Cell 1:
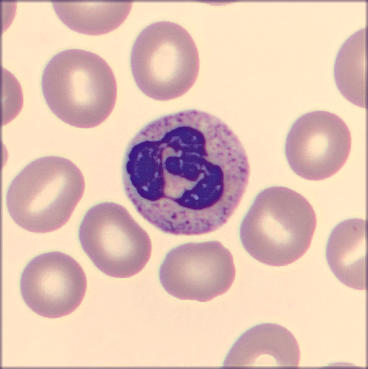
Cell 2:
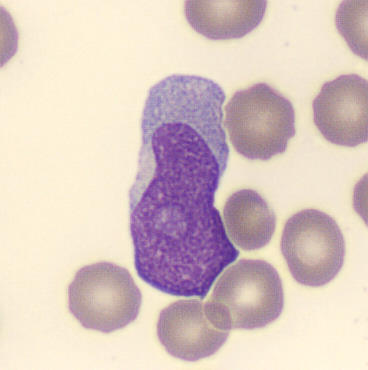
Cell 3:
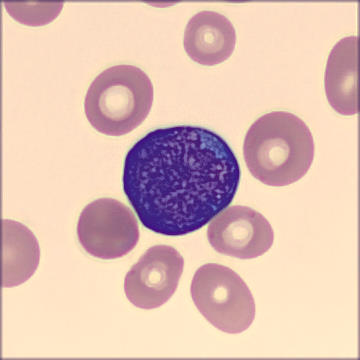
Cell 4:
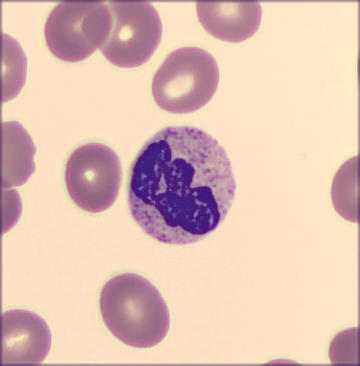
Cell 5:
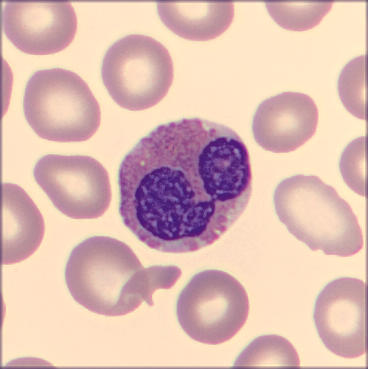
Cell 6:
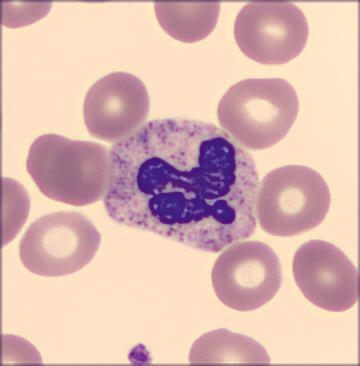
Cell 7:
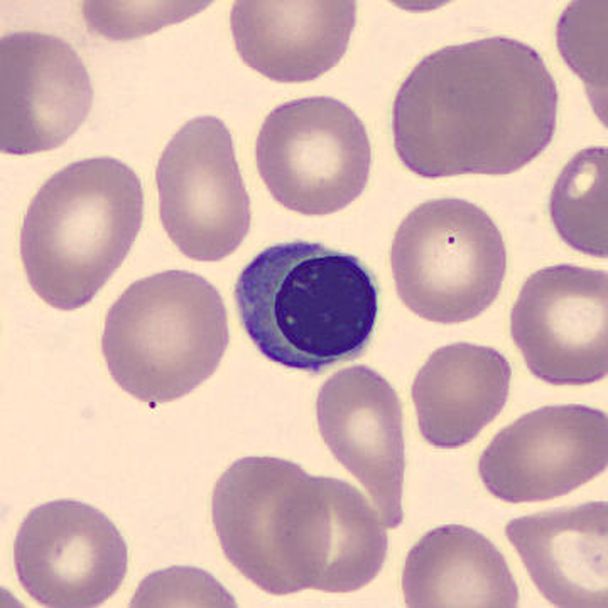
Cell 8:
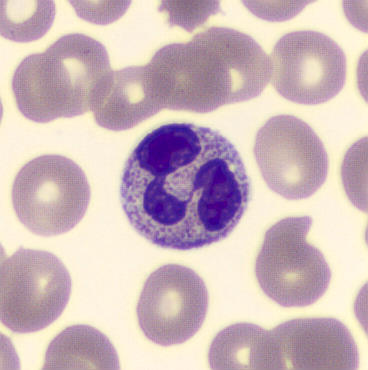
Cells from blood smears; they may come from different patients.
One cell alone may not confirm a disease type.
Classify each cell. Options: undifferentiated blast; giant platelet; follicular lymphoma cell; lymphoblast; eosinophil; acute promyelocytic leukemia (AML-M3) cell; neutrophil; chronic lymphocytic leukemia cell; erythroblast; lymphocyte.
Cell 1: neutrophil
Cell 2: undifferentiated blast
Cell 3: lymphoblast
Cell 4: neutrophil
Cell 5: eosinophil
Cell 6: neutrophil
Cell 7: erythroblast
Cell 8: neutrophil